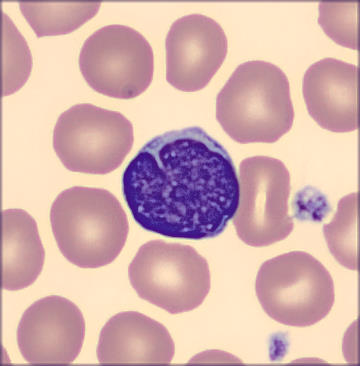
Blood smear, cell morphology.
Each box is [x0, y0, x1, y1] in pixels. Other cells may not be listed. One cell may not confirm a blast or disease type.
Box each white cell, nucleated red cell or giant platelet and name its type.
Follicular lymphoma cell: [122, 124, 239, 241]